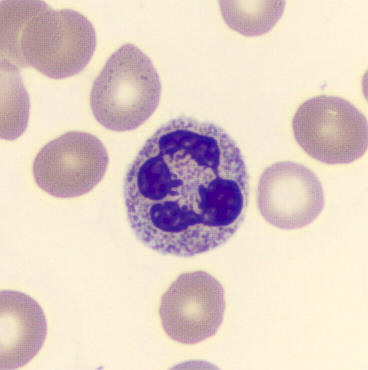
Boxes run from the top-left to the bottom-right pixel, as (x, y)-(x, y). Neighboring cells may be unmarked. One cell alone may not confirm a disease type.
Microscope photo of a blood film.
(122, 113)-(253, 261): neutrophil